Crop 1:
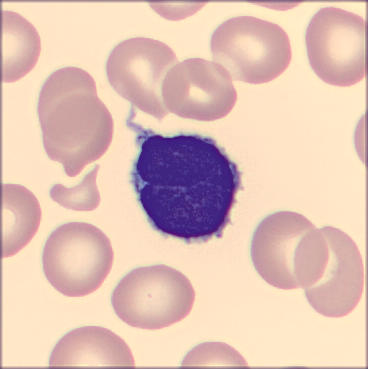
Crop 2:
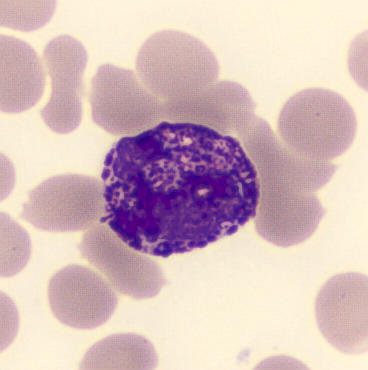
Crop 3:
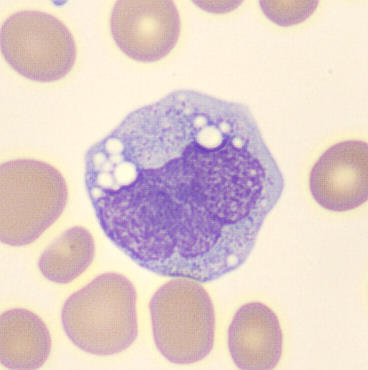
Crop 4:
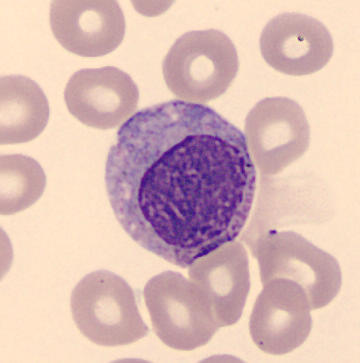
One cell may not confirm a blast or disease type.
Cells from blood smears; they may come from different patients.
Crop 1: Sézary cell
Crop 2: basophil
Crop 3: monocyte
Crop 4: myelocyte